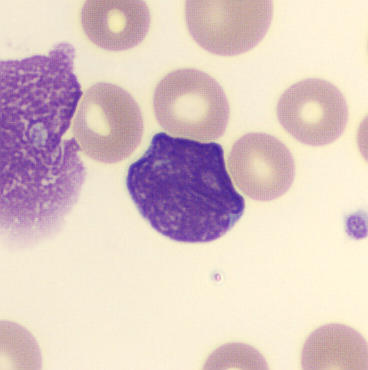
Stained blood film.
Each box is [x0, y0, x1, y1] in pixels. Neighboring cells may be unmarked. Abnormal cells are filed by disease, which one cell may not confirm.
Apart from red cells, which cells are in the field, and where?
Lysed cell: [0, 48, 92, 236]
Mantle cell lymphoma cell: [124, 130, 246, 246]